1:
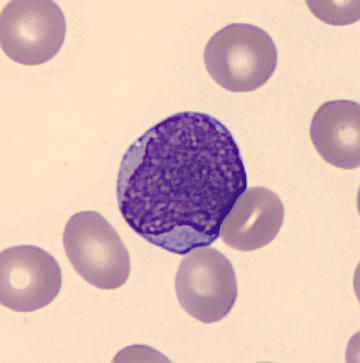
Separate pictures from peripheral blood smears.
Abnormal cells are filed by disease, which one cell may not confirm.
Myeloblast.
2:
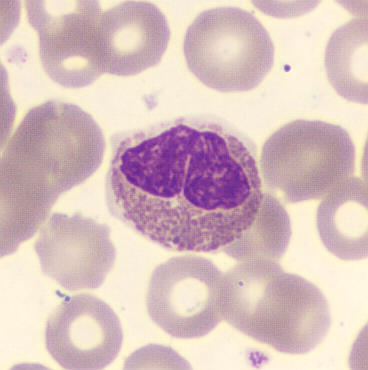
Eosinophil.